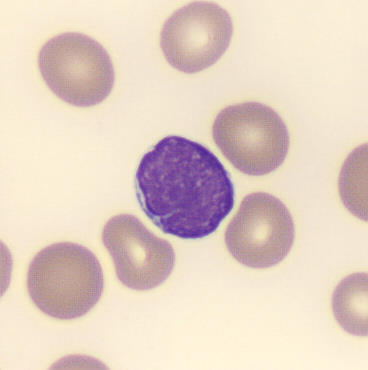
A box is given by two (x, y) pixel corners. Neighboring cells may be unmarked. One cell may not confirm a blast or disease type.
Blood smear, cell morphology.
Follicular lymphoma cell: (133, 133)-(235, 240)